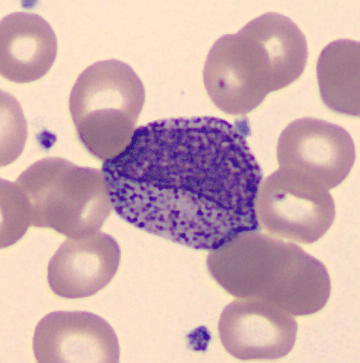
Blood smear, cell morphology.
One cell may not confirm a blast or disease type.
Cell type: myelocyte.